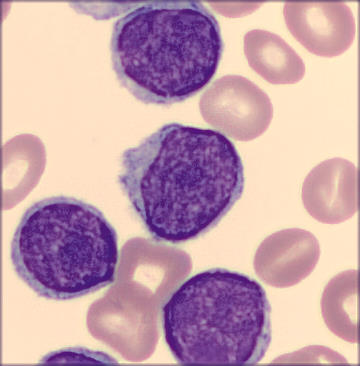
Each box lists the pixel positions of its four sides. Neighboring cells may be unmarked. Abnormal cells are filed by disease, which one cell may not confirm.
Stained blood film.
4 cells are marked: chronic lymphocytic leukemia cell (4).
Chronic lymphocytic leukemia cell: left=9, top=194, right=117, bottom=301
Chronic lymphocytic leukemia cell: left=108, top=0, right=223, bottom=108
Chronic lymphocytic leukemia cell: left=119, top=120, right=246, bottom=243
Chronic lymphocytic leukemia cell: left=160, top=265, right=274, bottom=365